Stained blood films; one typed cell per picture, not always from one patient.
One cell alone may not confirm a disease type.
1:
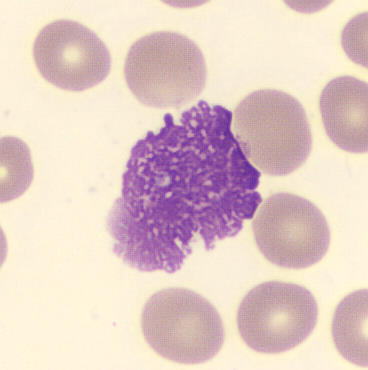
Lysed cell.
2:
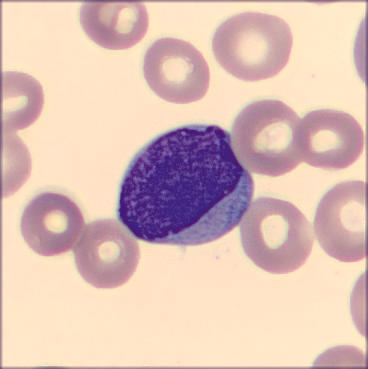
Myeloblast.
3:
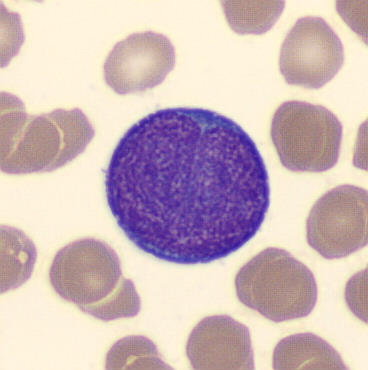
Myeloblast.
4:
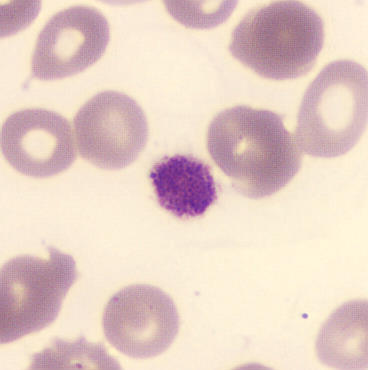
Giant platelet.